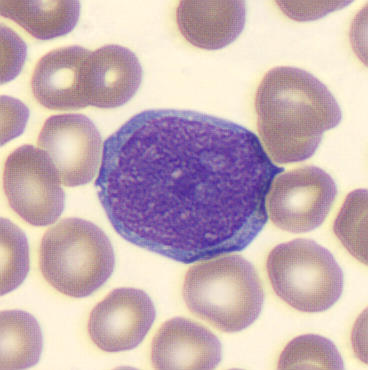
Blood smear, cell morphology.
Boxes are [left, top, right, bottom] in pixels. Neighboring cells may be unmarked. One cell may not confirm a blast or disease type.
Myeloblast: [93, 100, 278, 266]